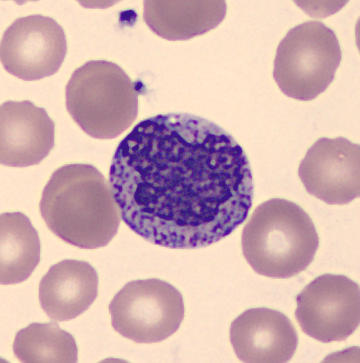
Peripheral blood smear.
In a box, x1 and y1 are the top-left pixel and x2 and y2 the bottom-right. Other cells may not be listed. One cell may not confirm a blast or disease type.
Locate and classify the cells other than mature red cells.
Metamyelocyte: x1=107 y1=109 x2=255 y2=251